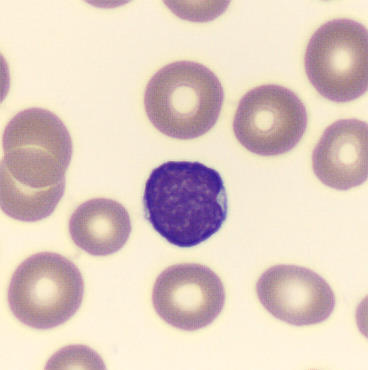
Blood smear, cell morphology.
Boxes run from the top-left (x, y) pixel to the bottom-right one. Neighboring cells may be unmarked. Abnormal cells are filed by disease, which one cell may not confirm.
Follicular lymphoma cell: (141, 155) to (230, 249)